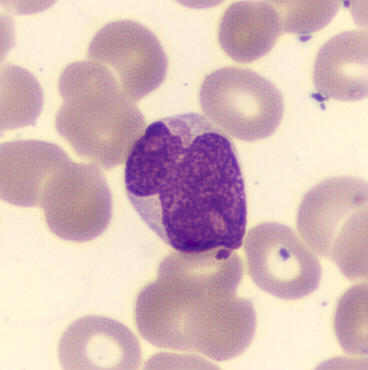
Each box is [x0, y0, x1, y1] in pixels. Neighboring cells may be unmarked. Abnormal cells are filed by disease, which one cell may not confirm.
Microscope photo of a blood film.
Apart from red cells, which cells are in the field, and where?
Myeloblast: [123, 111, 249, 259]